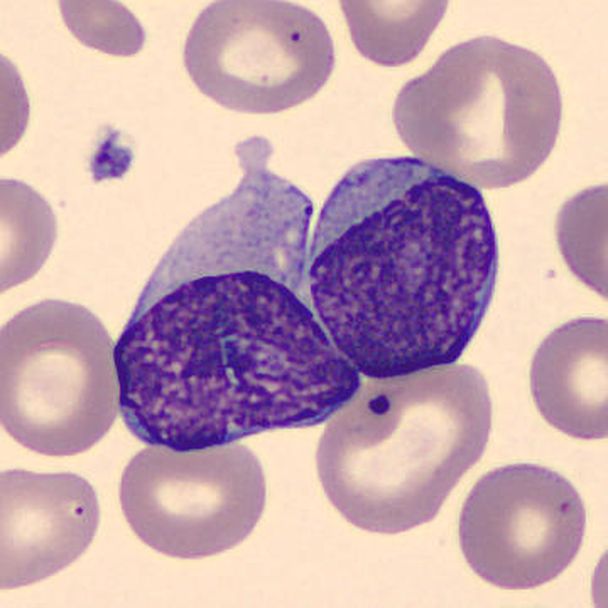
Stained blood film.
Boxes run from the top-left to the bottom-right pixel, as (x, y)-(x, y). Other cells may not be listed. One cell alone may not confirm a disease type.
(109, 161)-(355, 455): myeloblast
(307, 153)-(502, 376): myeloblast